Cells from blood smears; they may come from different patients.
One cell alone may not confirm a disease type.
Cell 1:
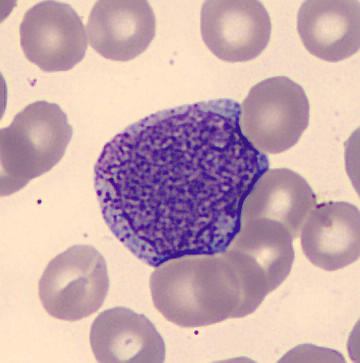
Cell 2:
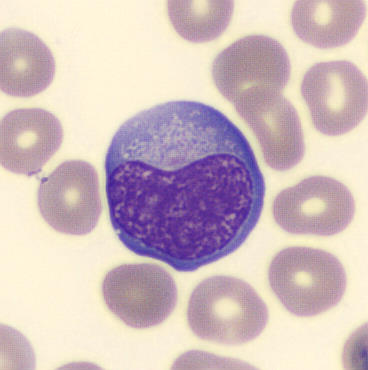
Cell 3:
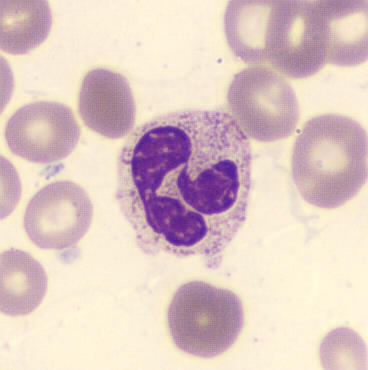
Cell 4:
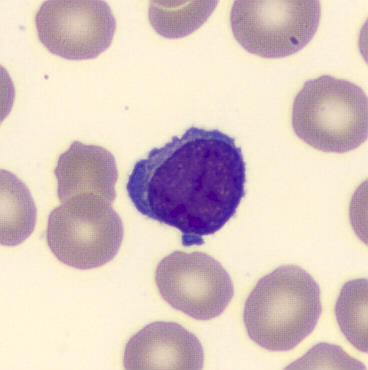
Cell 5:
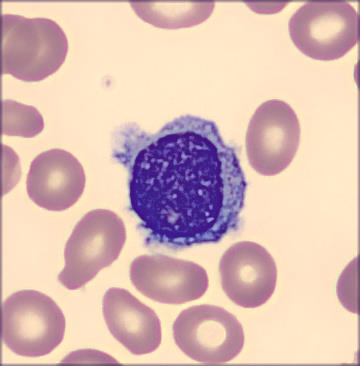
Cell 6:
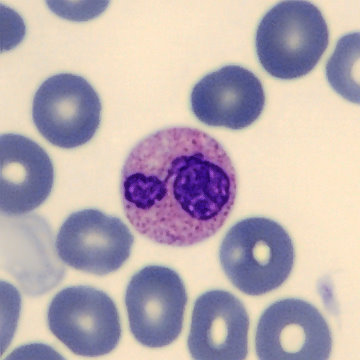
Cell 1: promyelocyte
Cell 2: hyperbasophilic/activated lymphocyte
Cell 3: neutrophil
Cell 4: lymphocyte
Cell 5: lymphocyte
Cell 6: neutrophil